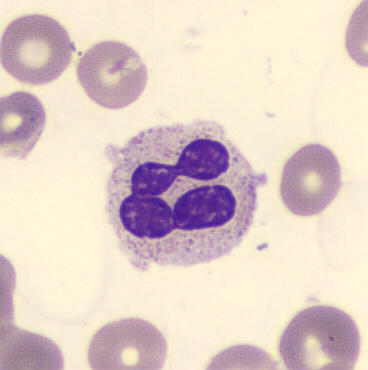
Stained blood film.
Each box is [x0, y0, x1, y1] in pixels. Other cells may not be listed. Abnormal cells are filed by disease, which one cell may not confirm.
Neutrophil: [101, 118, 259, 271]